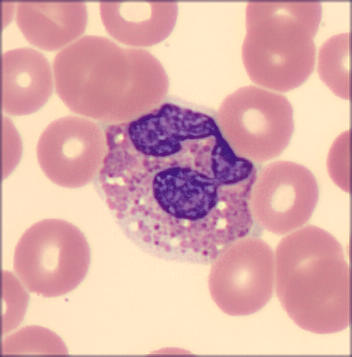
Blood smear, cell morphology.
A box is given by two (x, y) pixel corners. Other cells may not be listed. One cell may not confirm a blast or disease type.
Eosinophil: (96, 98)-(258, 268)